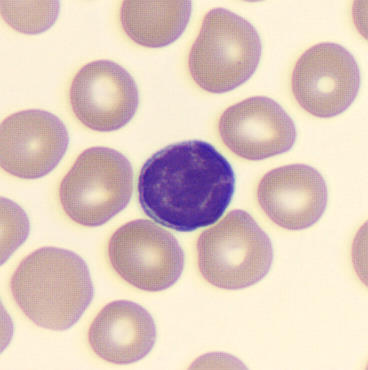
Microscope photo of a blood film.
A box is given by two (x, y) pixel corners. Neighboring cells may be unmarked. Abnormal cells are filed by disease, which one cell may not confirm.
Chronic lymphocytic leukemia cell: (135, 135)-(238, 232)